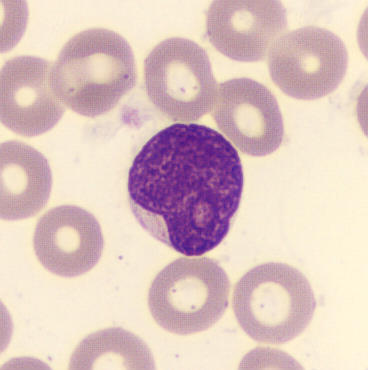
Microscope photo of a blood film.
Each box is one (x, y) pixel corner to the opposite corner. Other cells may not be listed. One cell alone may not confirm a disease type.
(125, 121) to (246, 256): myeloblast